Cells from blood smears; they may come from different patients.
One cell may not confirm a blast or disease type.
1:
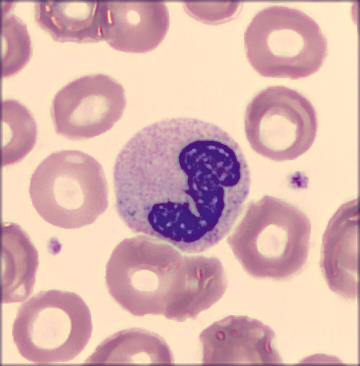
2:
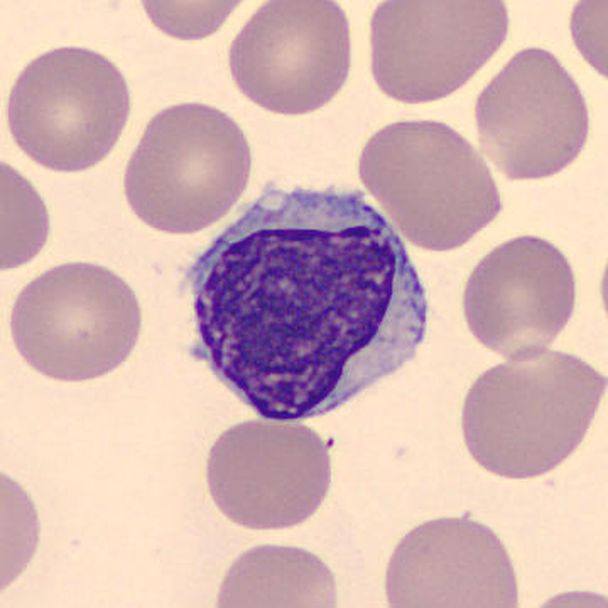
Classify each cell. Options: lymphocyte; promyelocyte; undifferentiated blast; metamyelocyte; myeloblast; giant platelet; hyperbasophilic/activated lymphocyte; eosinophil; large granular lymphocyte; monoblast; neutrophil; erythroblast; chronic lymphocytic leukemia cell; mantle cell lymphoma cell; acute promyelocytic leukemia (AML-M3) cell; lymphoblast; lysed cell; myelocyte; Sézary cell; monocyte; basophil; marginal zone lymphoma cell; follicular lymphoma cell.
1: neutrophil
2: marginal zone lymphoma cell